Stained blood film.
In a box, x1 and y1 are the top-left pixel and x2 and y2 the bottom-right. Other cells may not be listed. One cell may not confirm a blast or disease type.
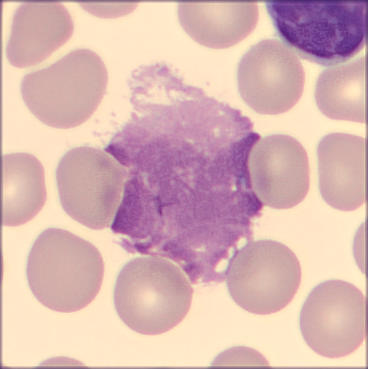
Lysed cell: x1=102 y1=93 x2=264 y2=291